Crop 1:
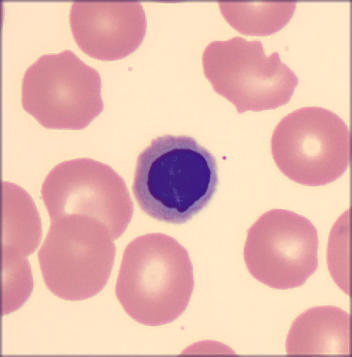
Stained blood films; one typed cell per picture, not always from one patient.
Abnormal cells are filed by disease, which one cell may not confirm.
Erythroblast.
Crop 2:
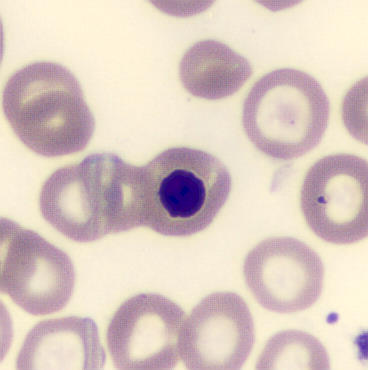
Erythroblast.
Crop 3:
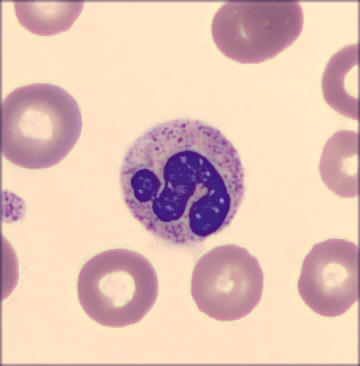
Neutrophil.
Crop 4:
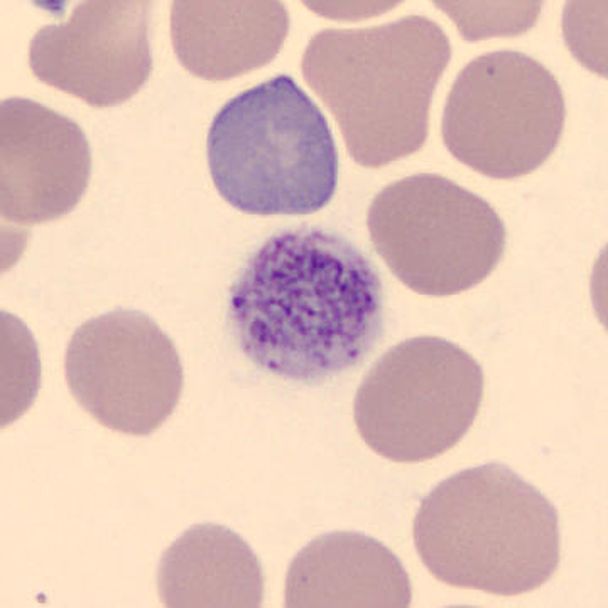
Giant platelet.